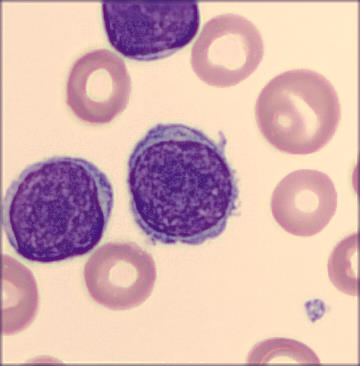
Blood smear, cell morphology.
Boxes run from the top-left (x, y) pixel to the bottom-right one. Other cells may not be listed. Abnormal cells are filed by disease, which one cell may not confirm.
(2, 154) to (113, 263): chronic lymphocytic leukemia cell
(124, 121) to (240, 247): chronic lymphocytic leukemia cell